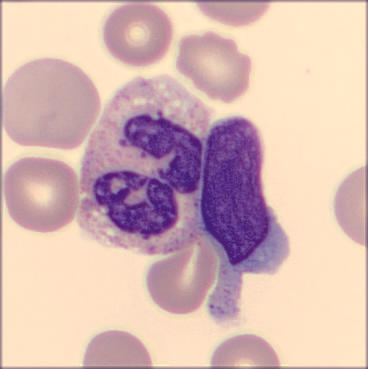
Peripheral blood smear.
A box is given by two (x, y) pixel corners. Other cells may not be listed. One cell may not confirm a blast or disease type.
Neutrophil: (66, 48)-(182, 251)
Lymphocyte: (192, 95)-(324, 279)